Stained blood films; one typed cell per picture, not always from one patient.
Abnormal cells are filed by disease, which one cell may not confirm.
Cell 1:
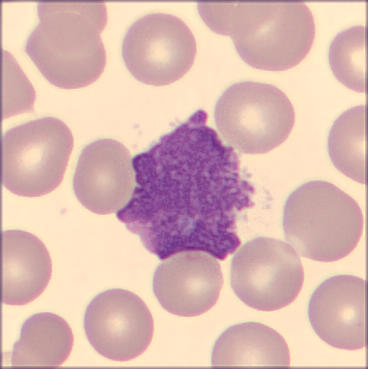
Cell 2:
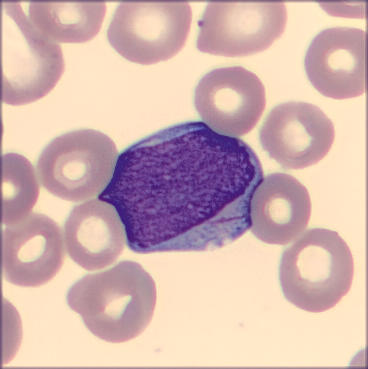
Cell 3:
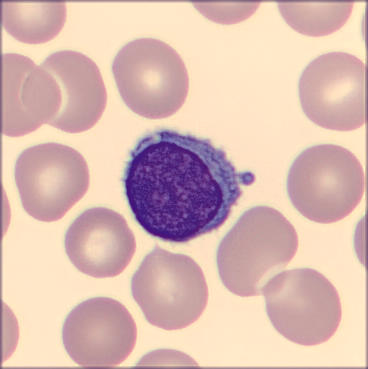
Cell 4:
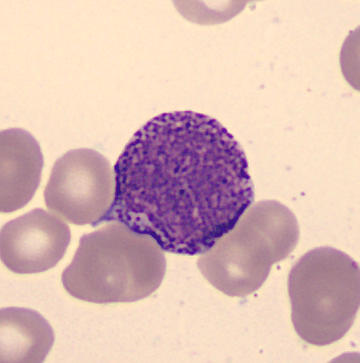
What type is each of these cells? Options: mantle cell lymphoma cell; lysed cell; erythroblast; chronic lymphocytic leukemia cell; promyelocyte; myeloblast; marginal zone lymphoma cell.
Cell 1: lysed cell
Cell 2: myeloblast
Cell 3: marginal zone lymphoma cell
Cell 4: promyelocyte